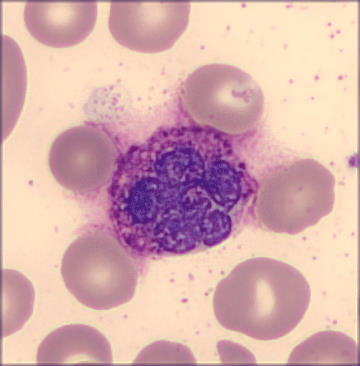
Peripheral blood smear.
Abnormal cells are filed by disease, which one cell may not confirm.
This is a basophil.